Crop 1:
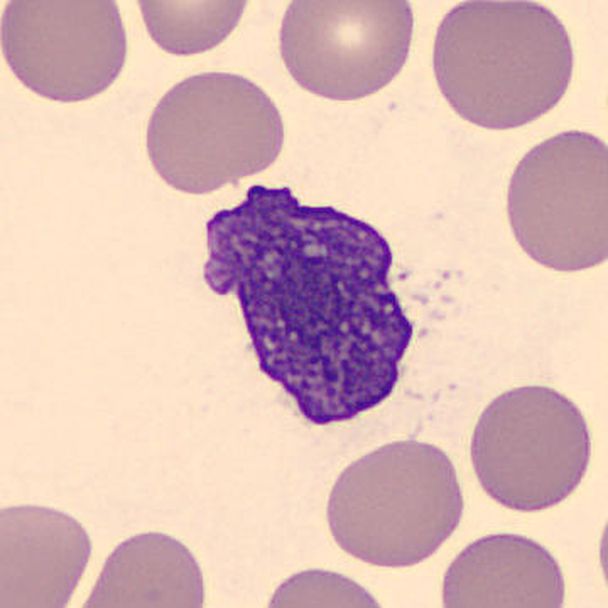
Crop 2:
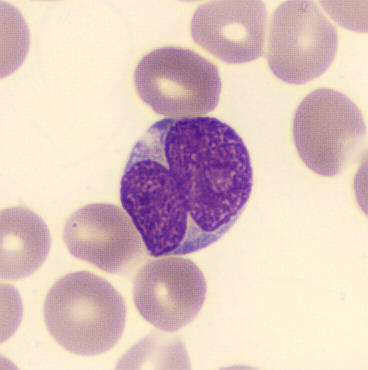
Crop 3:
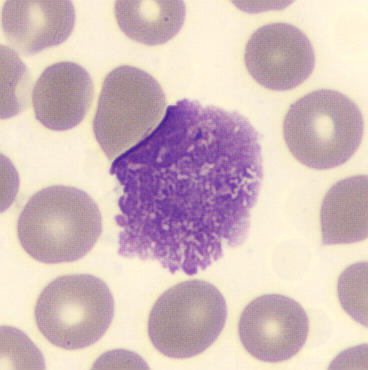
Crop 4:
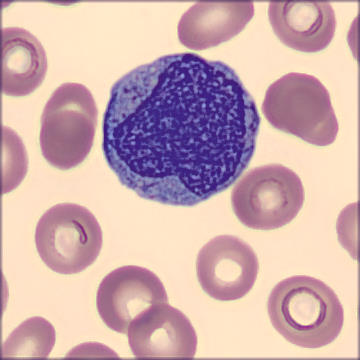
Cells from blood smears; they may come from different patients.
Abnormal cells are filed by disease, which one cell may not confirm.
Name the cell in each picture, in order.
Crop 1: lysed cell
Crop 2: undifferentiated blast or myeloblast (labeled differently on repeated readings)
Crop 3: lysed cell
Crop 4: acute promyelocytic leukemia (AML-M3) cell